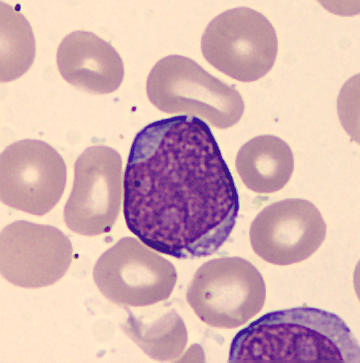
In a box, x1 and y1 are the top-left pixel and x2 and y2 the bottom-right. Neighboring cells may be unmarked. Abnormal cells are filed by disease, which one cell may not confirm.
Peripheral blood smear.
x1=120 y1=114 x2=239 y2=260: myeloblast